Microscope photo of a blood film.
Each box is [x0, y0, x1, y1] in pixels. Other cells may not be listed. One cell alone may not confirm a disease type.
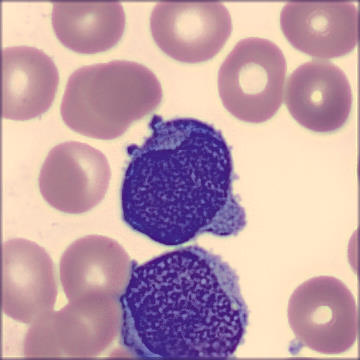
Acute promyelocytic leukemia (AML-M3) cell: [118, 115, 246, 246]
Acute promyelocytic leukemia (AML-M3) cell: [121, 263, 258, 360]